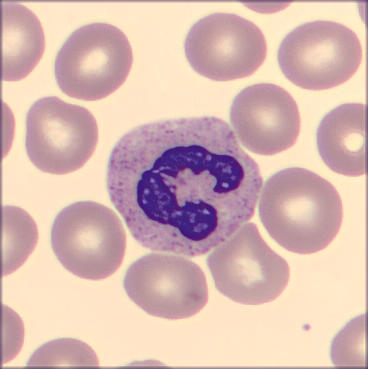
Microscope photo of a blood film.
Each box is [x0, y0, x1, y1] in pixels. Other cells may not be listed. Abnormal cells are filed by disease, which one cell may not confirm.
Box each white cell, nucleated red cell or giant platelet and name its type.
Neutrophil: [104, 115, 261, 260]